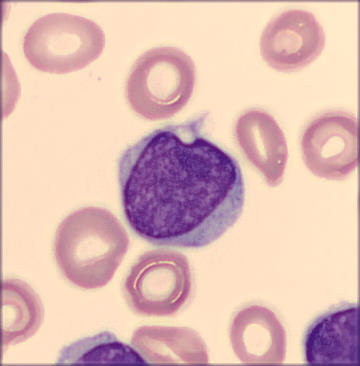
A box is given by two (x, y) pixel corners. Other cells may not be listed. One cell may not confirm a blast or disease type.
Blood smear, cell morphology.
Chronic lymphocytic leukemia cell: (117, 121)-(246, 249)